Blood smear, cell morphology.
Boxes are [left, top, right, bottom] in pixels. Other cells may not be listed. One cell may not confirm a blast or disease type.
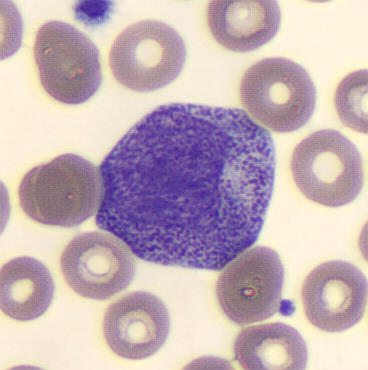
[90, 98, 281, 274]: promyelocyte